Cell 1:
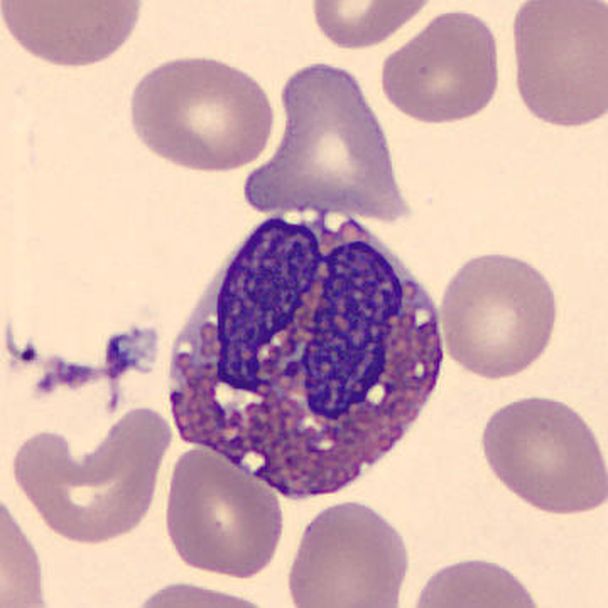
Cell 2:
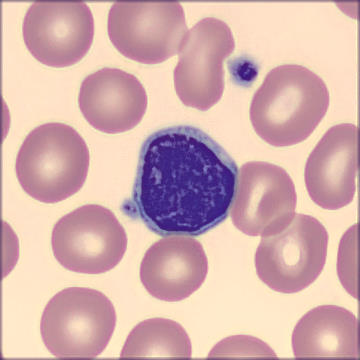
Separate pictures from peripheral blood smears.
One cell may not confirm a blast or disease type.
Cell 1: eosinophil
Cell 2: chronic lymphocytic leukemia cell